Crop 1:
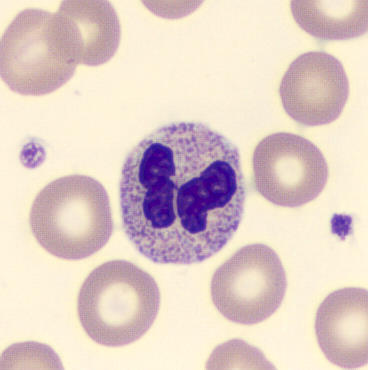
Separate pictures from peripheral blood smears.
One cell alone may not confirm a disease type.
Neutrophil.
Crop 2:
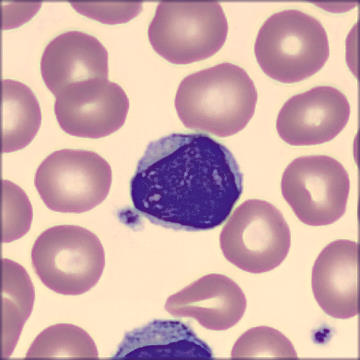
Chronic lymphocytic leukemia cell.
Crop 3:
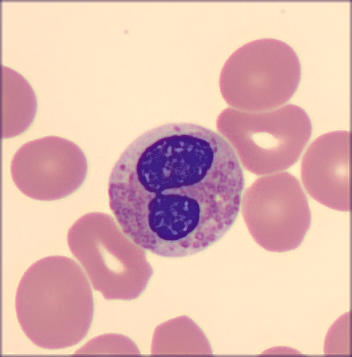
Eosinophil.